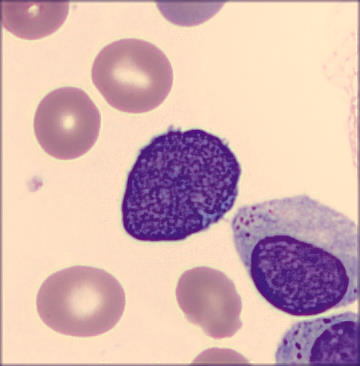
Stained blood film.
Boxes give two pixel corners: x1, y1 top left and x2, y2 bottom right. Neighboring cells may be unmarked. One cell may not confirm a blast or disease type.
x1=118 y1=125 x2=241 y2=243: lymphoblast
x1=223 y1=195 x2=349 y2=309: large granular lymphocyte